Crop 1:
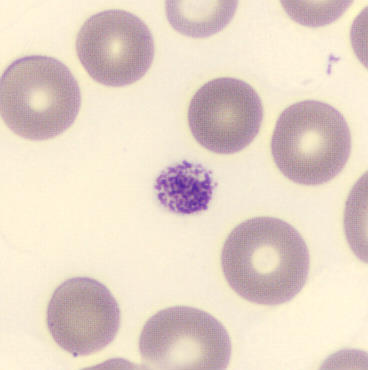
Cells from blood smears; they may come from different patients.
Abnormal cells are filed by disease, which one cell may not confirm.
Giant platelet.
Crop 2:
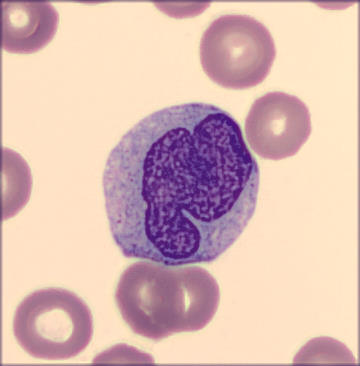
Monocyte.
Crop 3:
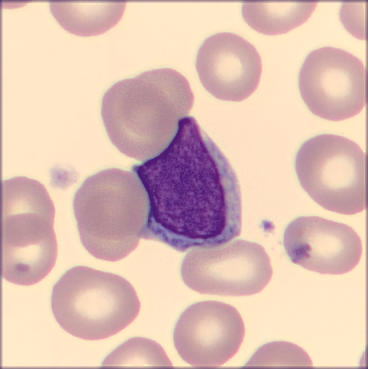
Lymphocyte.
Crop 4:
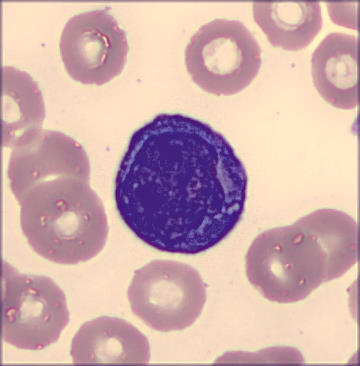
Hyperbasophilic/activated lymphocyte.